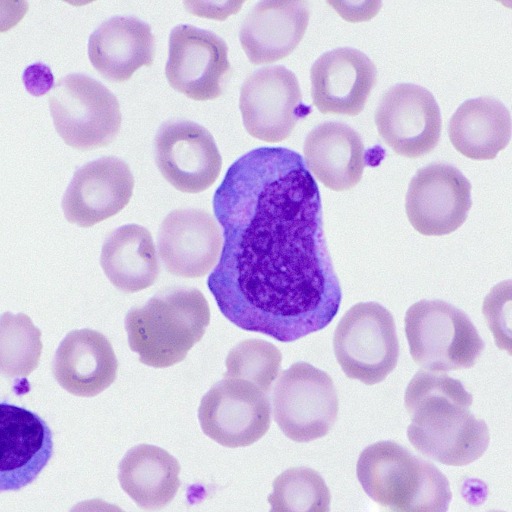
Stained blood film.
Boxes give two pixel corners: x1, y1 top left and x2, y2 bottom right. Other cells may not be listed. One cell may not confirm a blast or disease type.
Promyelocyte: x1=205 y1=144 x2=345 y2=342